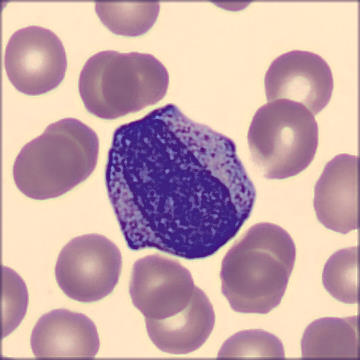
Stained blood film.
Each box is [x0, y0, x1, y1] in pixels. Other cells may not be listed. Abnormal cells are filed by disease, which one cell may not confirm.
[102, 104, 256, 260]: acute promyelocytic leukemia (AML-M3) cell